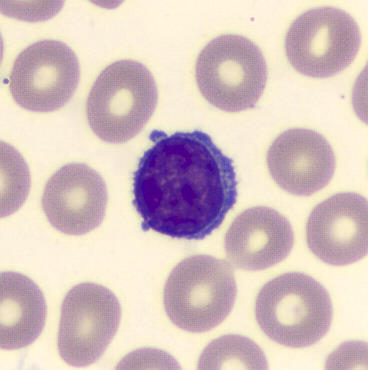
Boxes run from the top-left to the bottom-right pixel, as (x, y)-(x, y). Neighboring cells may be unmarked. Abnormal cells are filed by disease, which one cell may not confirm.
Stained blood film.
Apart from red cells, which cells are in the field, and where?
Lymphocyte: (130, 127)-(240, 242)